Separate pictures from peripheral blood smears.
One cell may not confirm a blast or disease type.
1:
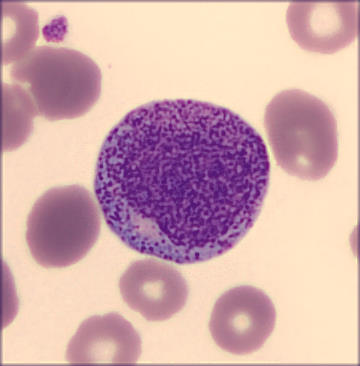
Promyelocyte.
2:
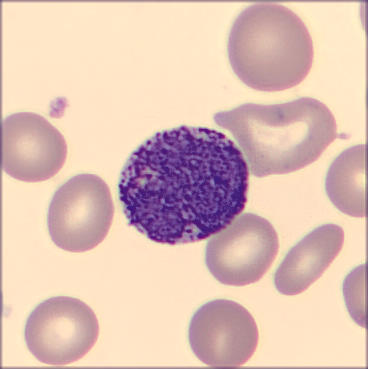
Basophil.
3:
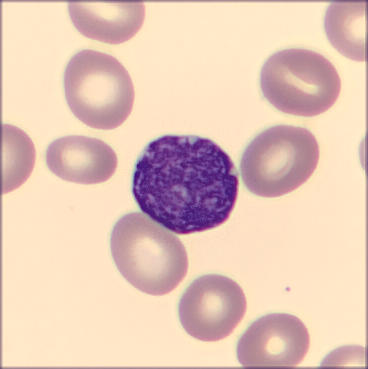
Lymphoblast.